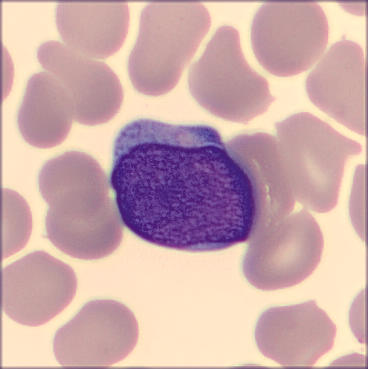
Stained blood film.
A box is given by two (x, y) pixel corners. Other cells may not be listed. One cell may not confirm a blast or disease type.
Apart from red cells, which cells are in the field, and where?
Myeloblast: (107, 118)-(259, 254)